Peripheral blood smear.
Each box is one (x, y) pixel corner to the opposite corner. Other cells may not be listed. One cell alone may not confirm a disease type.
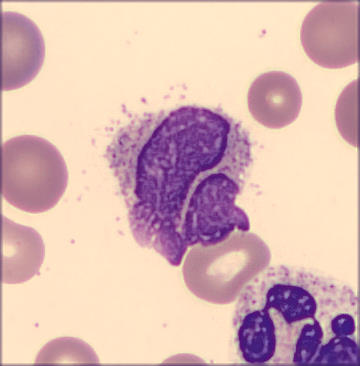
Lysed cell: (109, 104) to (253, 266)